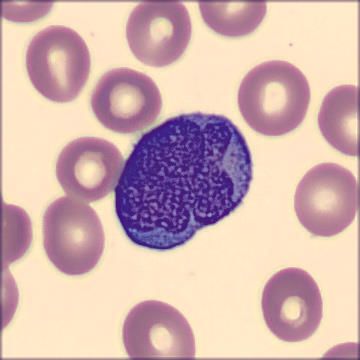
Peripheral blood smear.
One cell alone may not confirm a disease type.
The cell is an acute promyelocytic leukemia (AML-M3) cell.